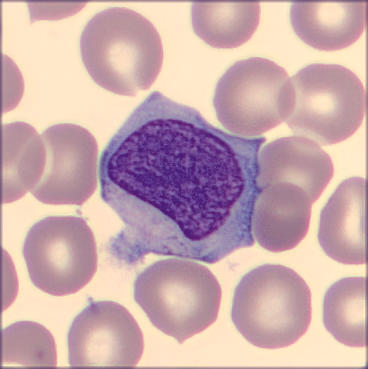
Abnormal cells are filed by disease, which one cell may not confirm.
Peripheral blood smear.
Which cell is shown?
This is a hyperbasophilic/activated lymphocyte.